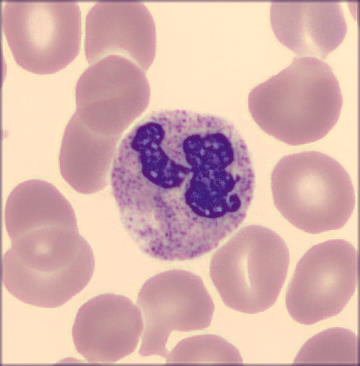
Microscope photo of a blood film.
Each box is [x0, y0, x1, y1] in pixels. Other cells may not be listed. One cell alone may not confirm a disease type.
[110, 107, 255, 263]: neutrophil